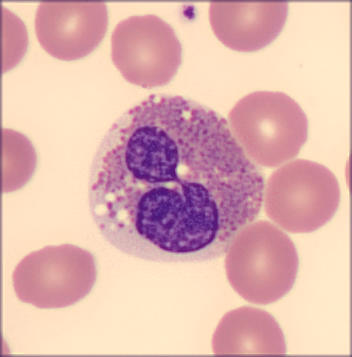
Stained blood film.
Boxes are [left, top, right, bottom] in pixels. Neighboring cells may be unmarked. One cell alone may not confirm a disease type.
Eosinophil: [87, 92, 262, 267]